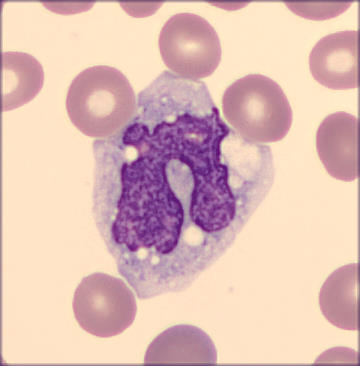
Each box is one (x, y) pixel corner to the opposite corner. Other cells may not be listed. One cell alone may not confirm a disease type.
Peripheral blood smear.
Monocyte: (88, 65) to (274, 304)